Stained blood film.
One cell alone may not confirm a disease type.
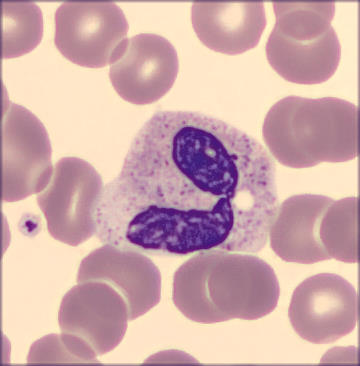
Neutrophil.